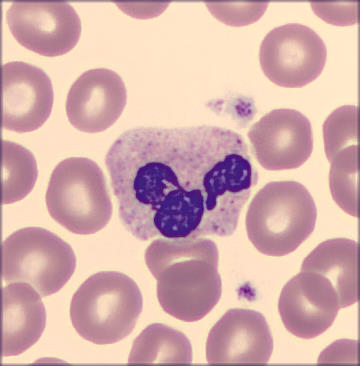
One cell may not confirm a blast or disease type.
Microscope photo of a blood film.
Classified as a neutrophil.